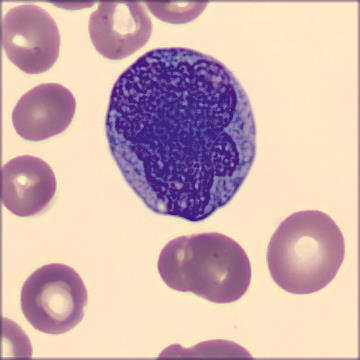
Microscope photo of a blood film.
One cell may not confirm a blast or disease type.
The cell is an acute promyelocytic leukemia (AML-M3) cell.